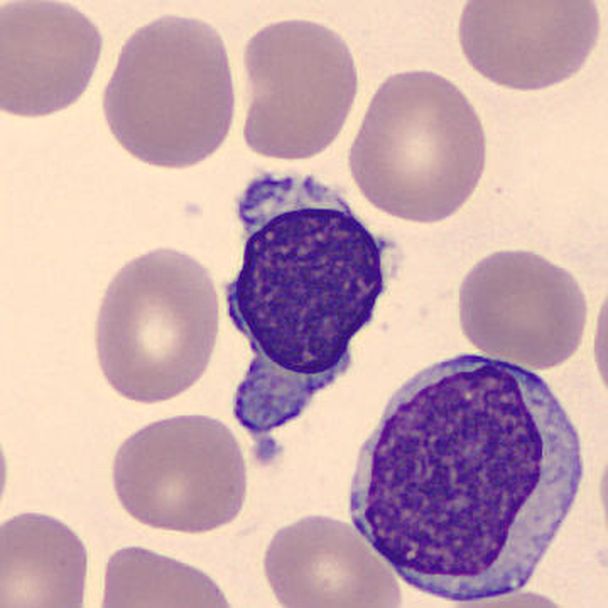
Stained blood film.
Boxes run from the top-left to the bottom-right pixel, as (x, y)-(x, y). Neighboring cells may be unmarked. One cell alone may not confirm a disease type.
Lymphocyte: (223, 156)-(387, 432)
Marginal zone lymphoma cell: (347, 352)-(583, 606)